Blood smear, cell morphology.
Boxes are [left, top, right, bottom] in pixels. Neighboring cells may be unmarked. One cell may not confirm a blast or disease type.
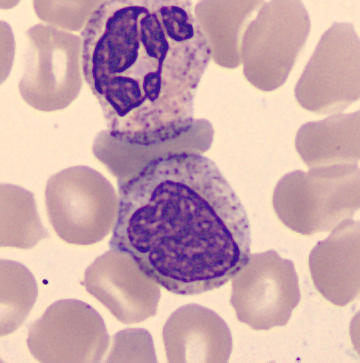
Neutrophil: [65, 2, 231, 134]
Myelocyte: [110, 152, 251, 296]